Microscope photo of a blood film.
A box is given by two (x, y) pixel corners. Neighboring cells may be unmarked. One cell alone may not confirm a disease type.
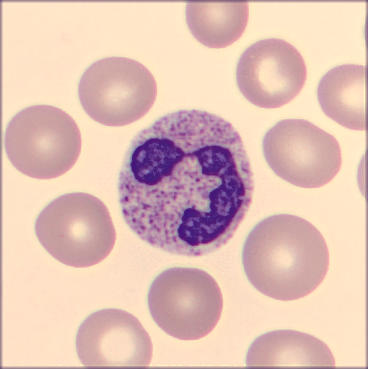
Neutrophil: (116, 105)-(255, 258)